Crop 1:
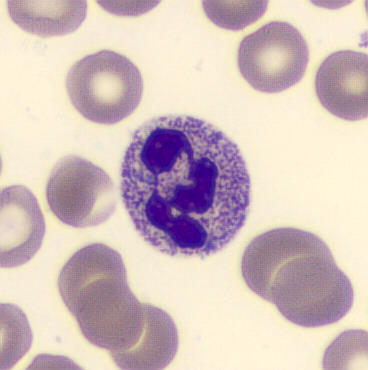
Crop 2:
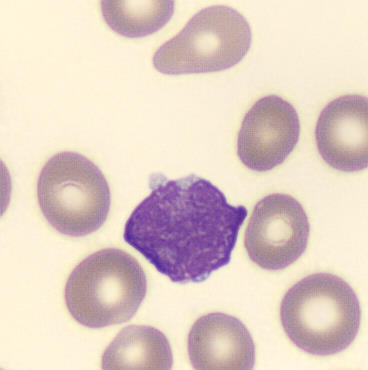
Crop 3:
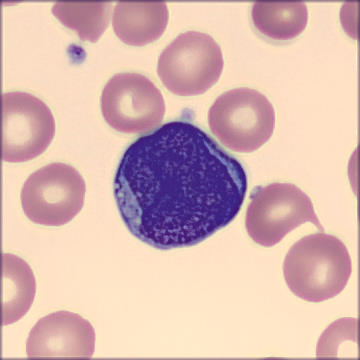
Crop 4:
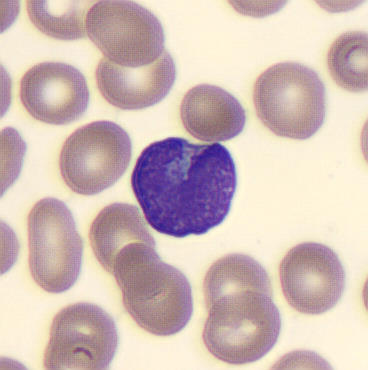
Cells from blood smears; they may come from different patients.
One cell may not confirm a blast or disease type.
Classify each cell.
Crop 1: neutrophil
Crop 2: undifferentiated blast
Crop 3: acute promyelocytic leukemia (AML-M3) cell
Crop 4: undifferentiated blast